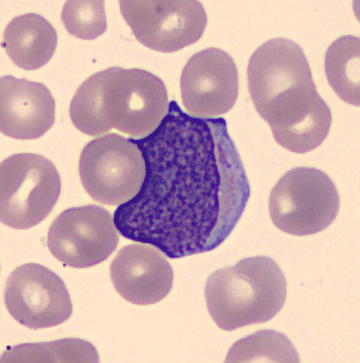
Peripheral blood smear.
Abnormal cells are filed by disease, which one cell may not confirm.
Myeloblast.